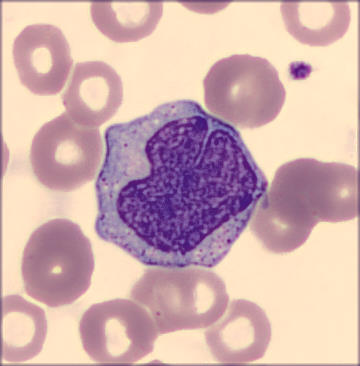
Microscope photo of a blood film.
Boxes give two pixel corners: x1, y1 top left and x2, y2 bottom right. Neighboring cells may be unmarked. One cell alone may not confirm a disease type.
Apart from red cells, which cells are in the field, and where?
Monocyte: x1=93 y1=98 x2=266 y2=270